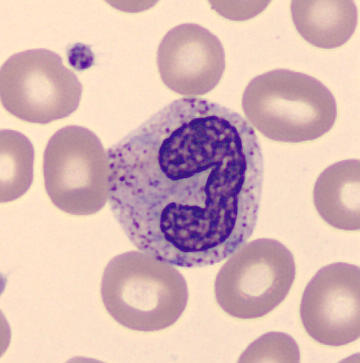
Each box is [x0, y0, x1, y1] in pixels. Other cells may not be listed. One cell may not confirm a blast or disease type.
Blood smear, cell morphology.
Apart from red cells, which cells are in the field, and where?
Metamyelocyte: [104, 97, 264, 270]